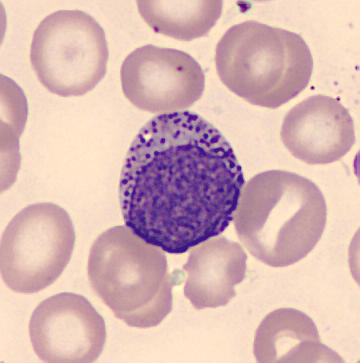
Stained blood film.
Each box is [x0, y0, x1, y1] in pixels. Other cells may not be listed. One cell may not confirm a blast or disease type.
Myelocyte: [117, 110, 245, 255]